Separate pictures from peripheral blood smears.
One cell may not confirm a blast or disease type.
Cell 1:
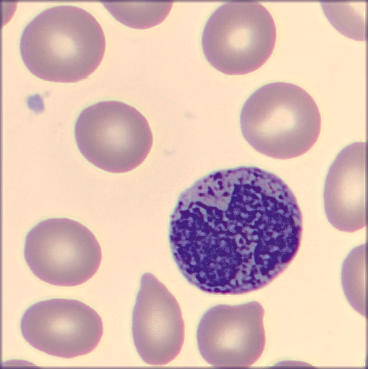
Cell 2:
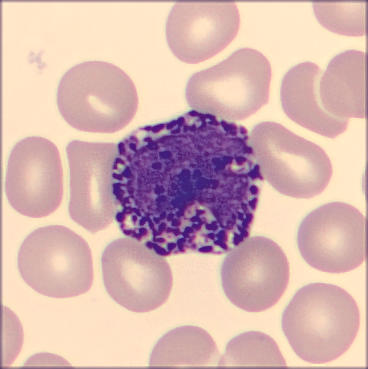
Cell 1: basophil
Cell 2: basophil